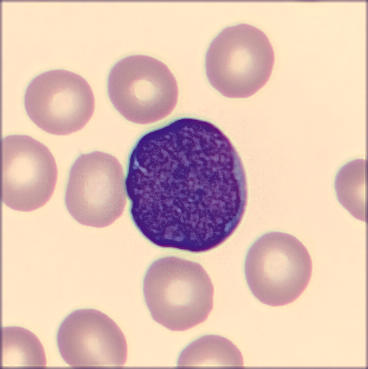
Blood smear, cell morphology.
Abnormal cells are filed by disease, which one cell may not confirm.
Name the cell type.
Lymphoblast.